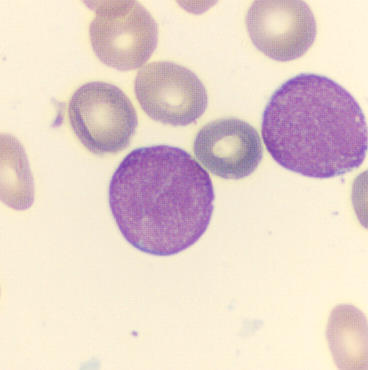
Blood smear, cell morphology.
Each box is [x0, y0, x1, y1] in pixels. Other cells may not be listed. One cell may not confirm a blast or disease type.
[107, 139, 216, 258]: lymphoblast
[259, 69, 364, 180]: lymphoblast